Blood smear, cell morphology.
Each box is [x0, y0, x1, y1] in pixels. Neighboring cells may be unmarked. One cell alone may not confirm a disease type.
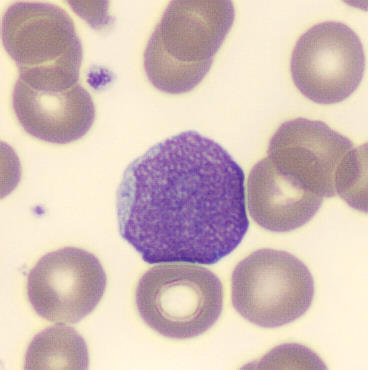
Undifferentiated blast: [113, 126, 250, 268]